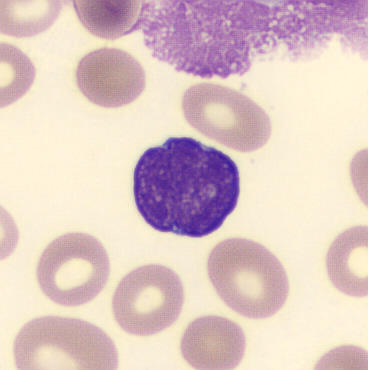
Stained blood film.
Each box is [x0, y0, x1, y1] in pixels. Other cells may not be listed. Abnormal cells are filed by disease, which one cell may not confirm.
Lysed cell: [108, 7, 368, 77]
Mantle cell lymphoma cell: [129, 133, 242, 240]